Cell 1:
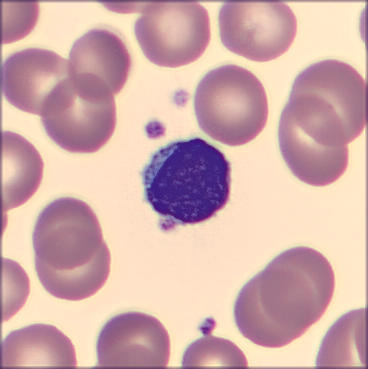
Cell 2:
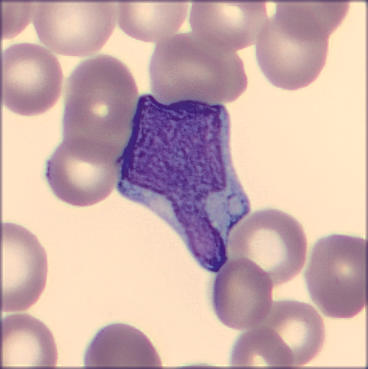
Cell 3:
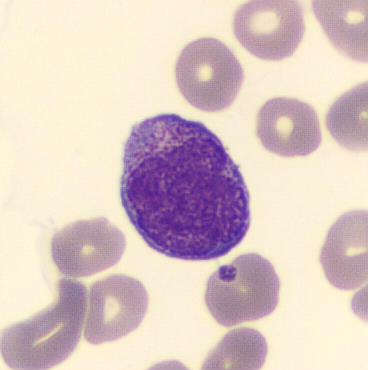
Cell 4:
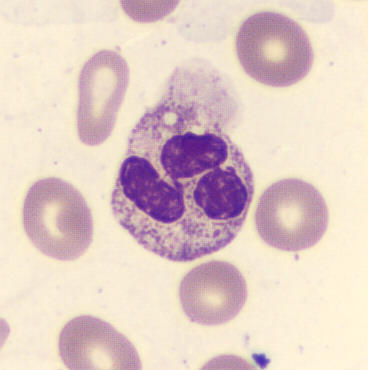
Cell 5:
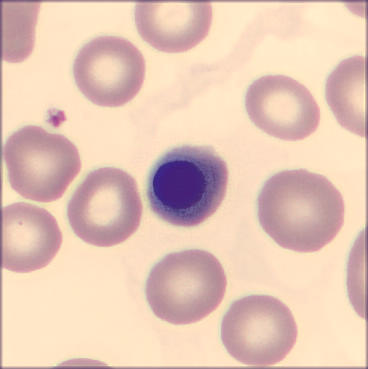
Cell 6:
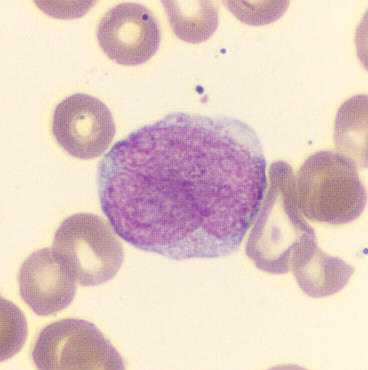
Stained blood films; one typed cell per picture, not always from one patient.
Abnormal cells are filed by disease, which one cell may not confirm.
Cell 1: lymphocyte
Cell 2: myeloblast
Cell 3: acute promyelocytic leukemia (AML-M3) cell
Cell 4: neutrophil
Cell 5: erythroblast
Cell 6: acute promyelocytic leukemia (AML-M3) cell